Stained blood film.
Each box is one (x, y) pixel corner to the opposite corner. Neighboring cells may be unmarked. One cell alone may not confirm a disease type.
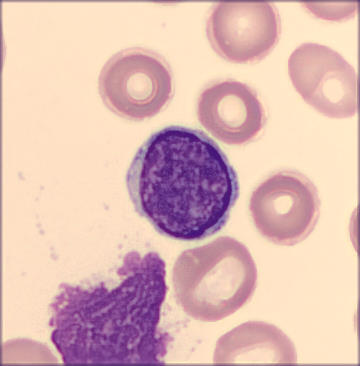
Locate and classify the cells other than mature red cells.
Lysed cell: (31, 246) to (190, 345)
Chronic lymphocytic leukemia cell: (125, 123) to (239, 241)